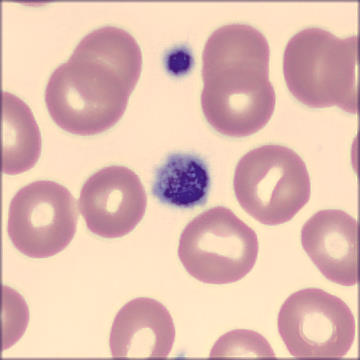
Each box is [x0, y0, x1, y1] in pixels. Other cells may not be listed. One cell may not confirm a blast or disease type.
Microscope photo of a blood film.
[144, 151, 210, 208]: giant platelet